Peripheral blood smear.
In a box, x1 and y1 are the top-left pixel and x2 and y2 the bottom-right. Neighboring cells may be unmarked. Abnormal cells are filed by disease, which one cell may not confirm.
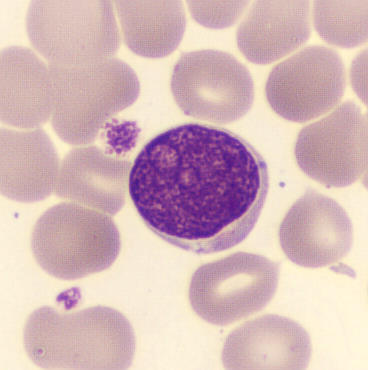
Myeloblast: x1=126 y1=122 x2=268 y2=257